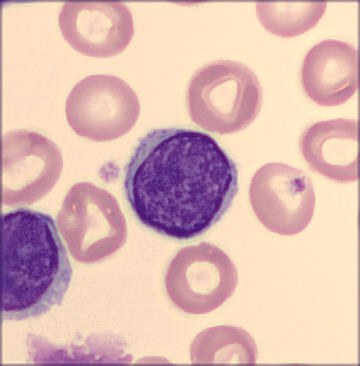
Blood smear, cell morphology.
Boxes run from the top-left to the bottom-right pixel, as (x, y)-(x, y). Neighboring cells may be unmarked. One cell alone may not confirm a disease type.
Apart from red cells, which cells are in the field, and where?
Chronic lymphocytic leukemia cell: (0, 192)-(86, 325)
Chronic lymphocytic leukemia cell: (124, 127)-(239, 239)